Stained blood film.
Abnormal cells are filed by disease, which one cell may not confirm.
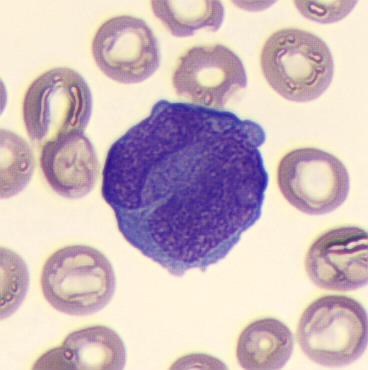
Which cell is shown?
This is an acute promyelocytic leukemia (AML-M3) cell.